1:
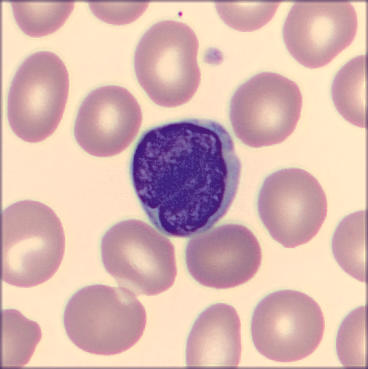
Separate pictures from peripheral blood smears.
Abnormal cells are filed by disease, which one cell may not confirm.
Sézary cell.
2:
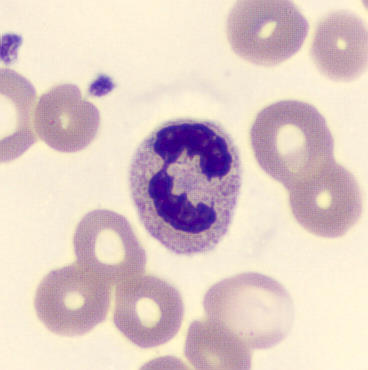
Neutrophil.
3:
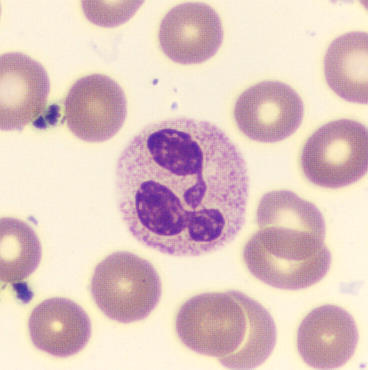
Neutrophil.
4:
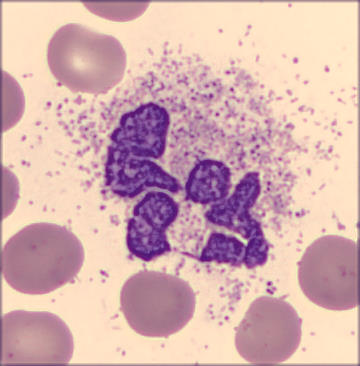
Lysed cell.